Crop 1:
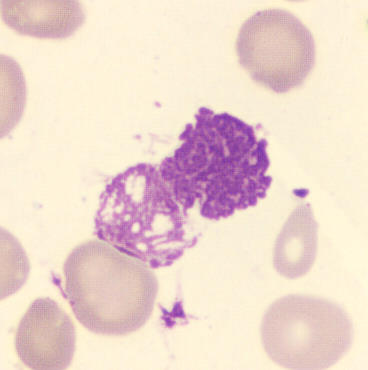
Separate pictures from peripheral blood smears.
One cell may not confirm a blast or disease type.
Lysed cell.
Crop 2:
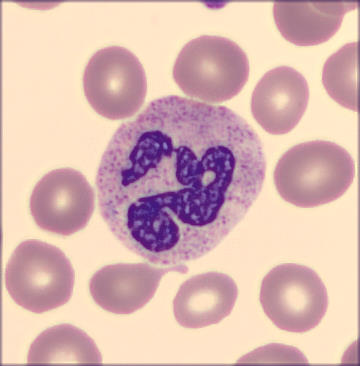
Neutrophil.
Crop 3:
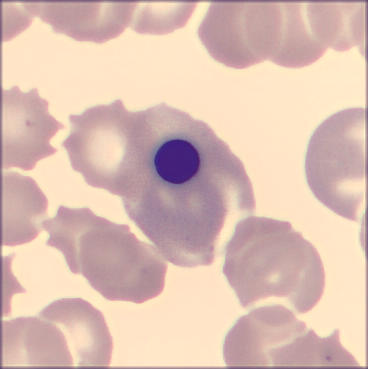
Erythroblast.